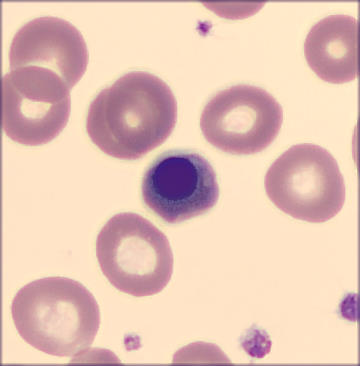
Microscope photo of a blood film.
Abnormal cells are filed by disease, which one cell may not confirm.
Erythroblast.